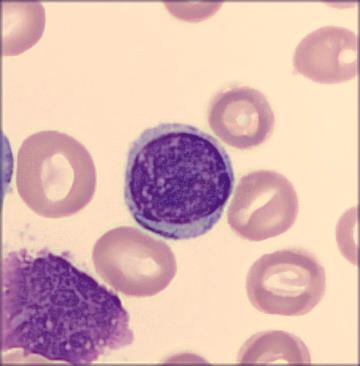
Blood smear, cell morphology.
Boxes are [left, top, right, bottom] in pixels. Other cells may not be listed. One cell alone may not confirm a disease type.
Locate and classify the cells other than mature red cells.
Lysed cell: [1, 237, 127, 355]
Chronic lymphocytic leukemia cell: [123, 120, 235, 241]